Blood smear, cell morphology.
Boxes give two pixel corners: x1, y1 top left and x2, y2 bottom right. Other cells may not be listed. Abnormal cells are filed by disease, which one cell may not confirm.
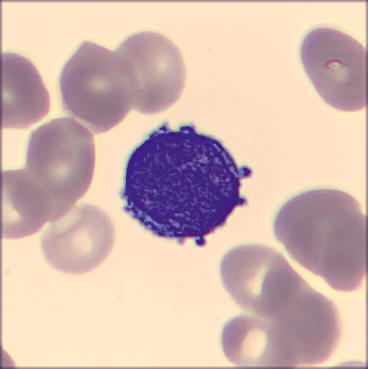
Acute promyelocytic leukemia (AML-M3) cell: x1=118 y1=120 x2=242 y2=244